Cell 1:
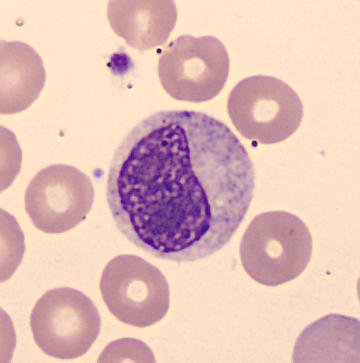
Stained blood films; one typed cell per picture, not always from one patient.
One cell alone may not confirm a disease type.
Myelocyte.
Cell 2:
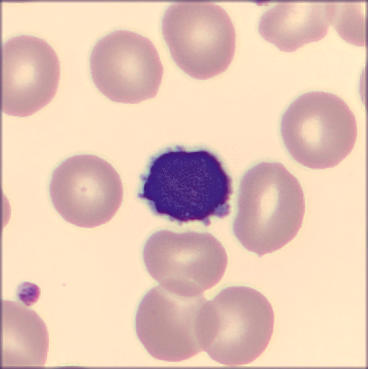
Lymphocyte.